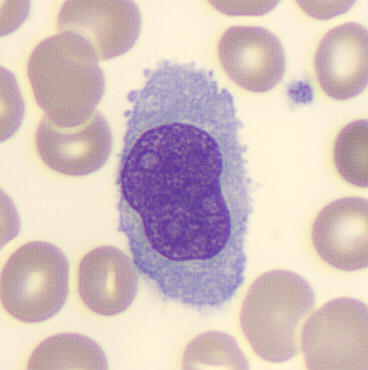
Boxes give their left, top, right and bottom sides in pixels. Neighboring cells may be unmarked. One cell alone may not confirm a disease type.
Peripheral blood smear.
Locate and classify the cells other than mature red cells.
Monoblast: left=112, top=58, right=256, bottom=315